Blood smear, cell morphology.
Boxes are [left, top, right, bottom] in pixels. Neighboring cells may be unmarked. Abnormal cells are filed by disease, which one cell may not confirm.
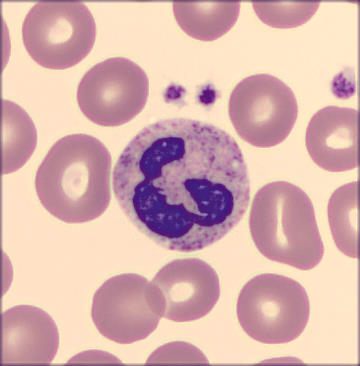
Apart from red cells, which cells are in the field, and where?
Neutrophil: [112, 116, 251, 255]